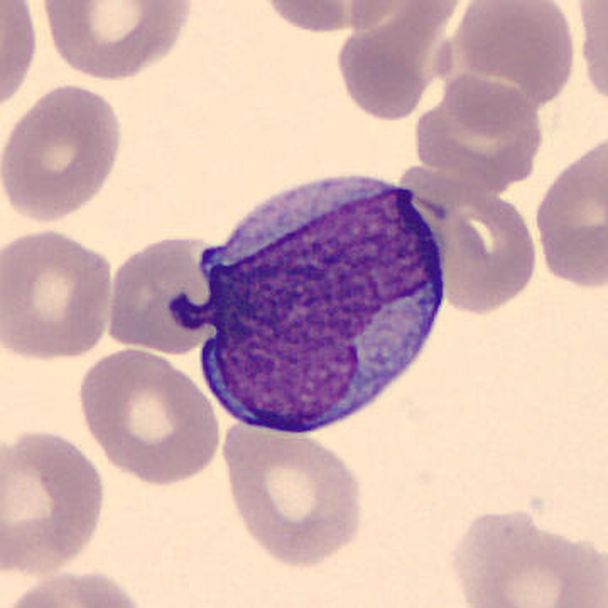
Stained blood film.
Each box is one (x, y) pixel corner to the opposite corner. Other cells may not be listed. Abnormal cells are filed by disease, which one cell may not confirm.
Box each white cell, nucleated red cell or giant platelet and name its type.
Myeloblast: (197, 172) to (448, 435)